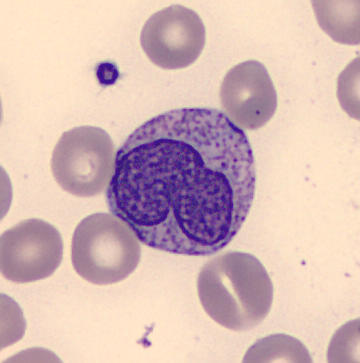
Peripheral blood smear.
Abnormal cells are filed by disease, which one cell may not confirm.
Metamyelocyte.